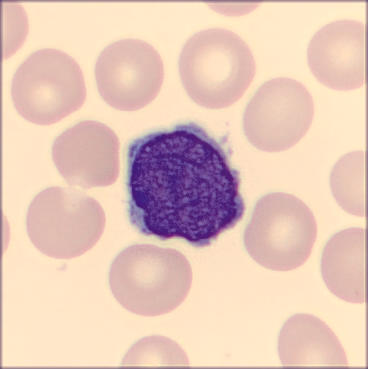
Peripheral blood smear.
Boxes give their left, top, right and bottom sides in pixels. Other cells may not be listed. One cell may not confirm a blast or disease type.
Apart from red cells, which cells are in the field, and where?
Sézary cell: left=125, top=120, right=244, bottom=248